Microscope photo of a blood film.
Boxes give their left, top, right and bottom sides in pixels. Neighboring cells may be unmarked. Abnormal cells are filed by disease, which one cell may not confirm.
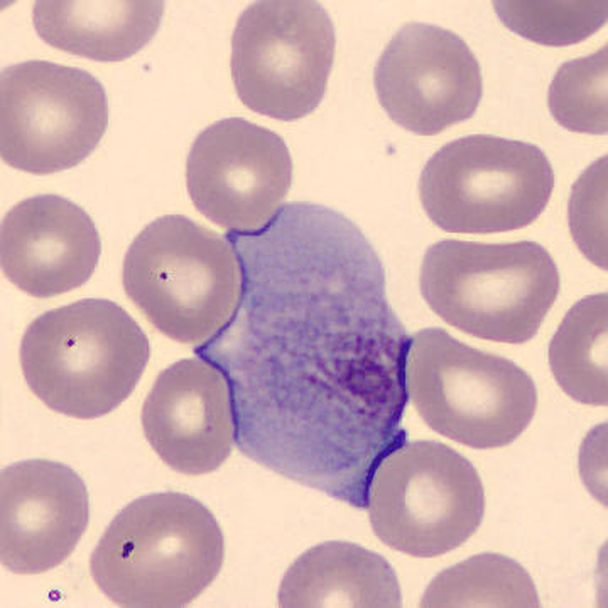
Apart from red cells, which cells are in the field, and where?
Giant platelet: left=199, top=202, right=417, bottom=510